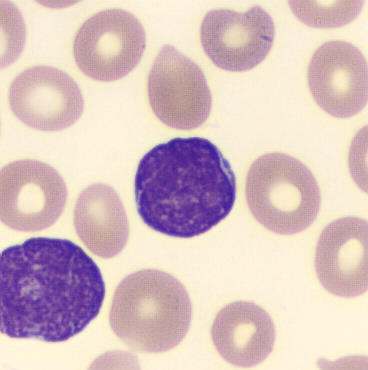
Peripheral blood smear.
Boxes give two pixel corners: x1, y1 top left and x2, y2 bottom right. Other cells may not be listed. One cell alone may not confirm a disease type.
Mantle cell lymphoma cell: x1=0 y1=234 x2=107 y2=344
Mantle cell lymphoma cell: x1=131 y1=134 x2=239 y2=241